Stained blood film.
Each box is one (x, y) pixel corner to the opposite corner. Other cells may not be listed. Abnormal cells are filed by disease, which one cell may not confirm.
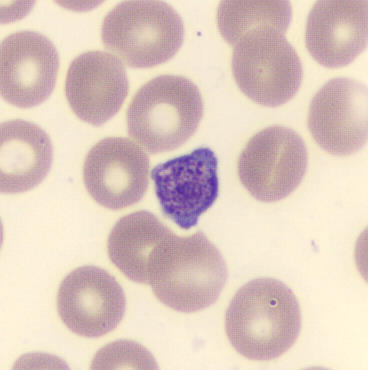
(151, 146) to (222, 229): giant platelet